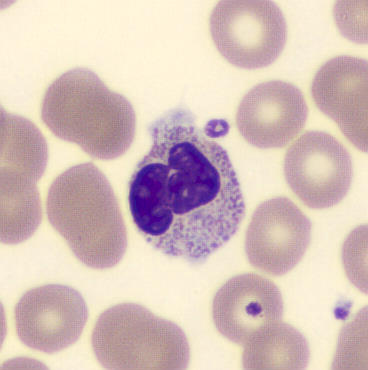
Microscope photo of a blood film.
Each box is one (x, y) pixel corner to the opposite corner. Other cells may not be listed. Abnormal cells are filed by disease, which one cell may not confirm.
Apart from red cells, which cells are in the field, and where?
Neutrophil: (126, 109) to (247, 265)